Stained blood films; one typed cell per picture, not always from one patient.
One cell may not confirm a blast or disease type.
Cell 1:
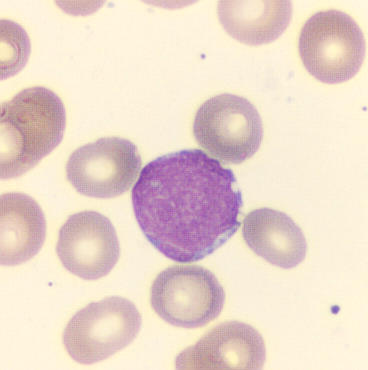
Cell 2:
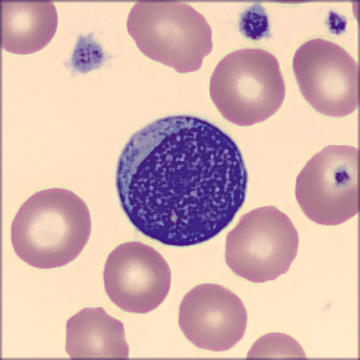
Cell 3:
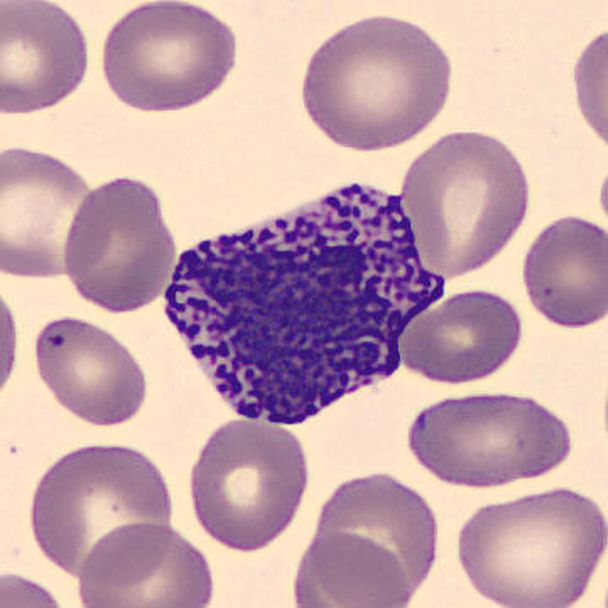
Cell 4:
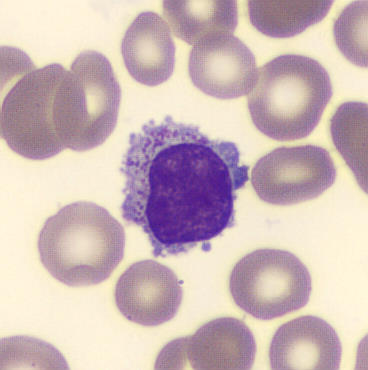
Cell 1: lymphoblast
Cell 2: myeloblast
Cell 3: basophil
Cell 4: large granular lymphocyte